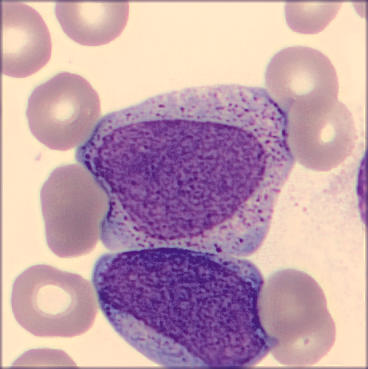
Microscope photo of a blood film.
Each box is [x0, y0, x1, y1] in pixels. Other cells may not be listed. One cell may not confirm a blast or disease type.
3 cells are marked: myeloblast (3).
[75, 81, 297, 261]: myeloblast
[87, 244, 273, 368]: myeloblast
[353, 116, 367, 262]: myeloblast